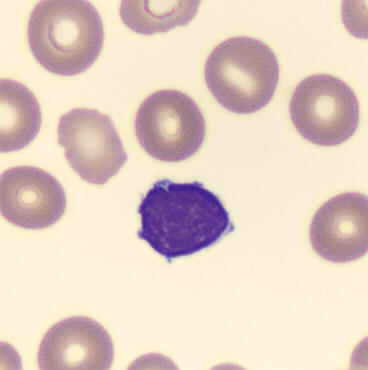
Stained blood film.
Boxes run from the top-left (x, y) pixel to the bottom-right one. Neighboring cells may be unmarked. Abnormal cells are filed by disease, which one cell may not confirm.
(134, 175) to (235, 261): follicular lymphoma cell